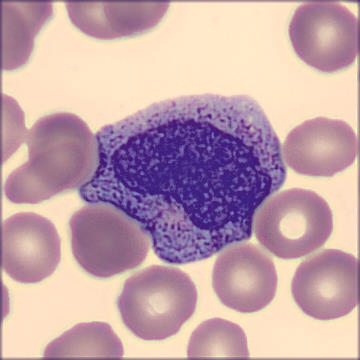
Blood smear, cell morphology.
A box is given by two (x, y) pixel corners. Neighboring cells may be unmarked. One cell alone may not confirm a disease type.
Acute promyelocytic leukemia (AML-M3) cell: (79, 90)-(290, 265)